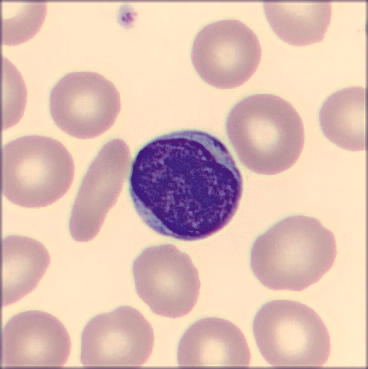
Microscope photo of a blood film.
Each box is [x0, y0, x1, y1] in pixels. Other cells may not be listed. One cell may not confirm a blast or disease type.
Chronic lymphocytic leukemia cell: [128, 126, 243, 241]